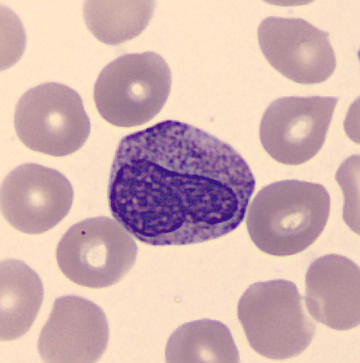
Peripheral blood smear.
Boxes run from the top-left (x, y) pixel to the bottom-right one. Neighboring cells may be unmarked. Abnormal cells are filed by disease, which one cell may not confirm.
(105, 117) to (255, 249): metamyelocyte